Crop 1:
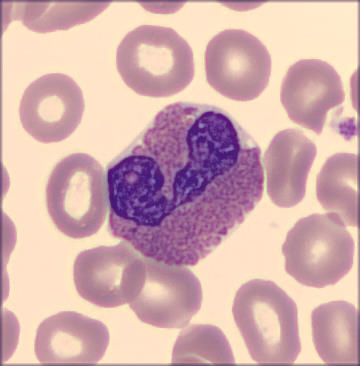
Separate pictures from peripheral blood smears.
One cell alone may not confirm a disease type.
Eosinophil.
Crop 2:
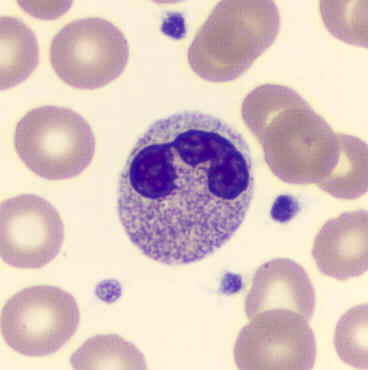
Neutrophil.
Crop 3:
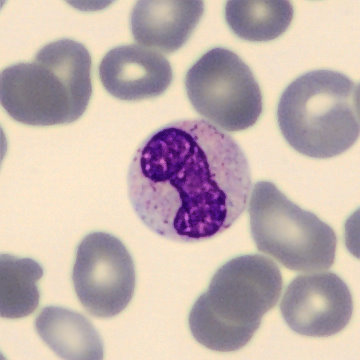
Neutrophil.